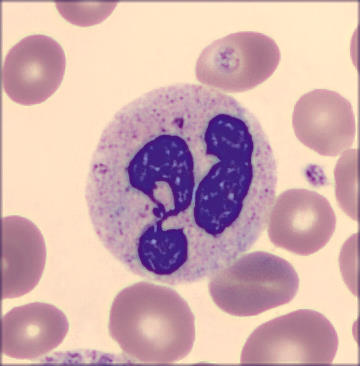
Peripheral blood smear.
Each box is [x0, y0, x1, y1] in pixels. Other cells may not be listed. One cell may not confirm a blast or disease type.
[84, 80, 270, 288]: neutrophil